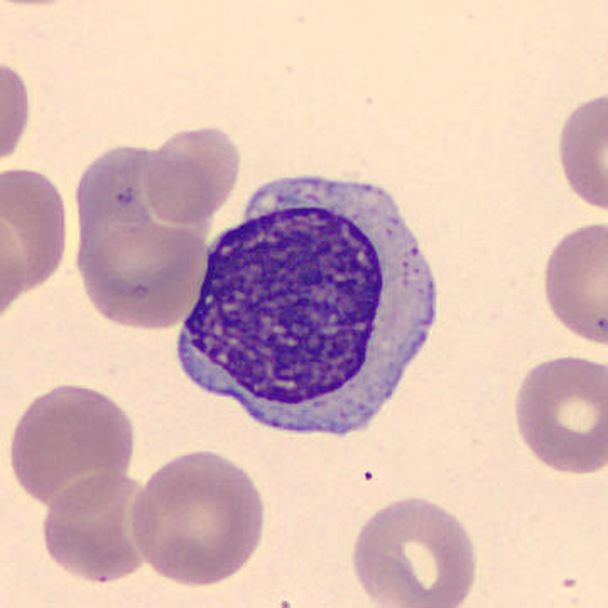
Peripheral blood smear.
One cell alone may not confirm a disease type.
This is a monoblast.